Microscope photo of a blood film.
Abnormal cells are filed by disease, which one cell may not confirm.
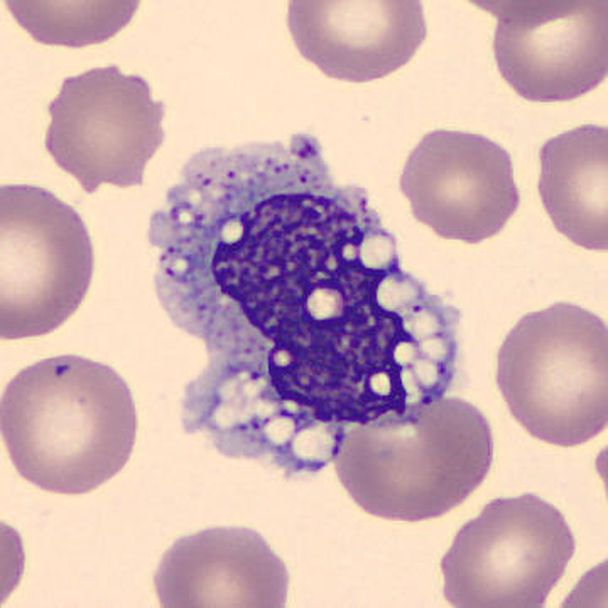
Monocyte.